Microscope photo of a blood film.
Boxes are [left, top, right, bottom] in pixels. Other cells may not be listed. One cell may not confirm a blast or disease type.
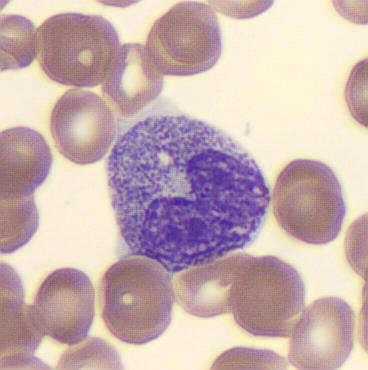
Metamyelocyte: [101, 105, 275, 277]